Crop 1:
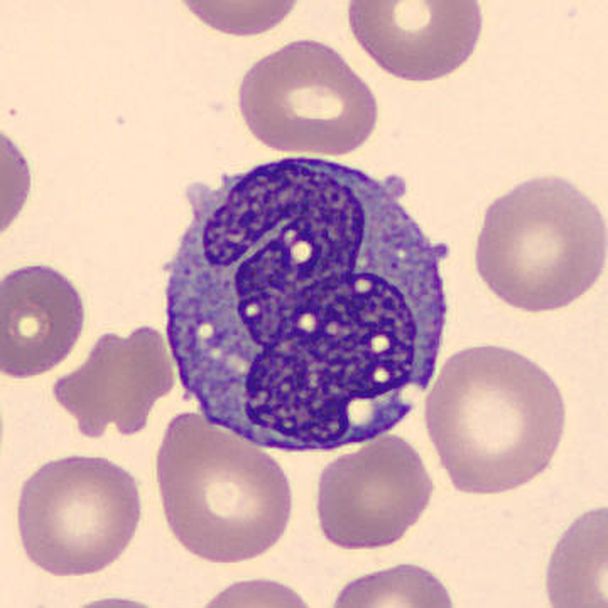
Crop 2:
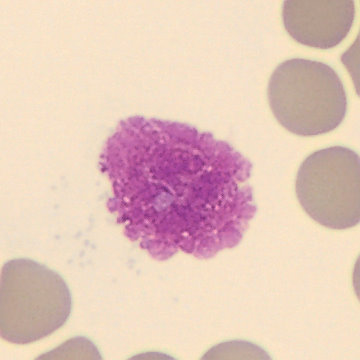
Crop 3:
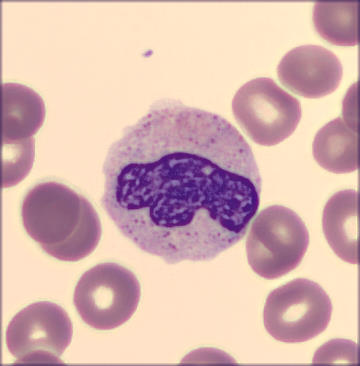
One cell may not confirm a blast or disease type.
Stained blood films; one typed cell per picture, not always from one patient.
Crop 1: monoblast
Crop 2: lysed cell
Crop 3: neutrophil